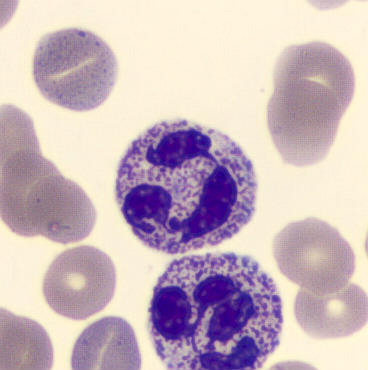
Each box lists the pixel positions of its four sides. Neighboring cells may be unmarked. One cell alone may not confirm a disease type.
Microscope photo of a blood film.
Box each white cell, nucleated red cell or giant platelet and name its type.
Neutrophil: left=113, top=116, right=260, bottom=258
Neutrophil: left=144, top=247, right=284, bottom=370